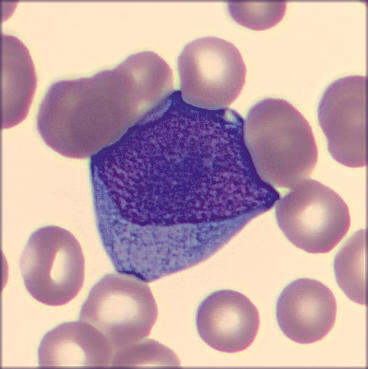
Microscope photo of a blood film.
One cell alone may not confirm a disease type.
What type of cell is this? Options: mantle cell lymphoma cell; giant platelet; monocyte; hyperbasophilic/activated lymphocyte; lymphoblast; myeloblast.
Lymphoblast.